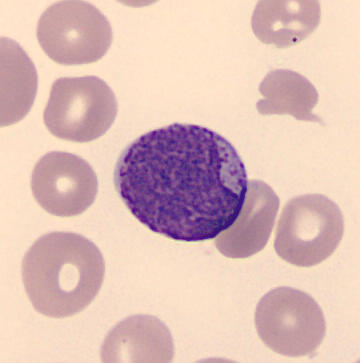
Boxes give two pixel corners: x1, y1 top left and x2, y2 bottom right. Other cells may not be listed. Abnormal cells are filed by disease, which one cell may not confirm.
Stained blood film.
Myelocyte: x1=113 y1=120 x2=249 y2=243